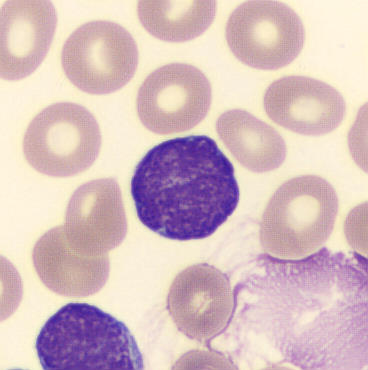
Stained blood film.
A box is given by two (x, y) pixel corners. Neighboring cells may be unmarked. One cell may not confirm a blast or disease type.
(129, 133)-(241, 243): mantle cell lymphoma cell
(202, 270)-(368, 370): lysed cell